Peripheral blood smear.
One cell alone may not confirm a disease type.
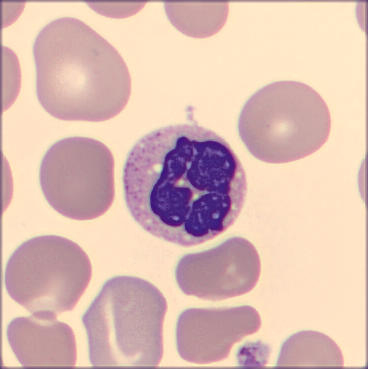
The cell is a neutrophil.